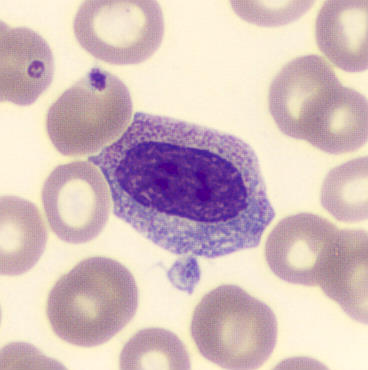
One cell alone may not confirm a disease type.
Peripheral blood smear.
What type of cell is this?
This is a myelocyte.